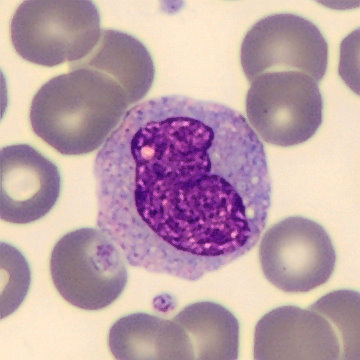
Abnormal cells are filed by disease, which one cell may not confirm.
Stained blood film.
Classified as a monocyte.